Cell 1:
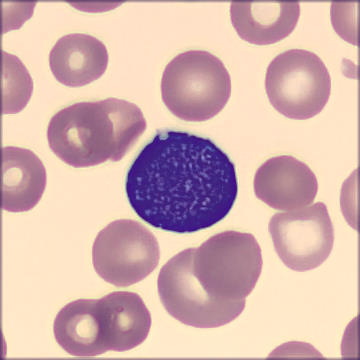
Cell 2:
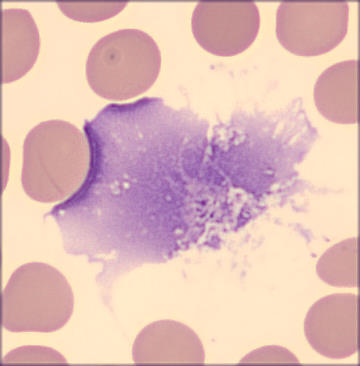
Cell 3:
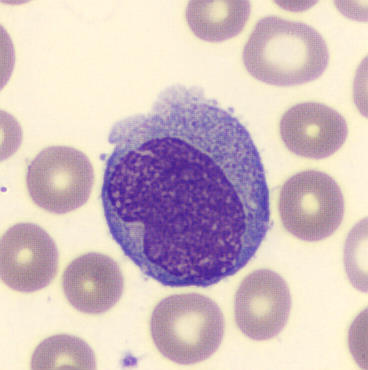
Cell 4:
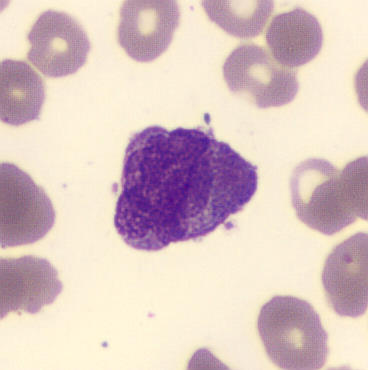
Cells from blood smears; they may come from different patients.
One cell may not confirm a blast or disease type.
Cell 1: lymphoblast
Cell 2: lysed cell
Cell 3: monocyte
Cell 4: acute promyelocytic leukemia (AML-M3) cell